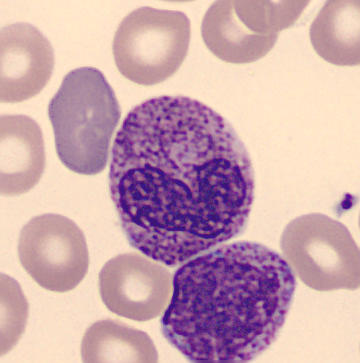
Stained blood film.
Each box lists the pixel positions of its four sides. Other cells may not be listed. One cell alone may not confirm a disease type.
Metamyelocyte: left=106, top=93, right=256, bottom=266